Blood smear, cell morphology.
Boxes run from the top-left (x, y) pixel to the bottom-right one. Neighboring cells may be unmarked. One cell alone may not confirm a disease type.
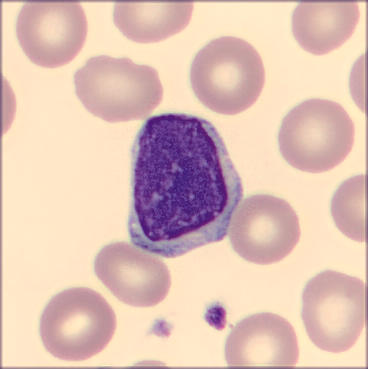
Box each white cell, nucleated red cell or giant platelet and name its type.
Chronic lymphocytic leukemia cell: (126, 109) to (242, 255)